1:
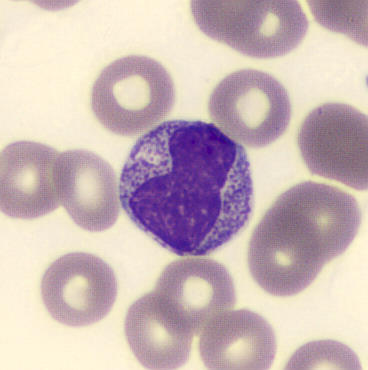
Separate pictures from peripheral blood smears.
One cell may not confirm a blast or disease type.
Metamyelocyte.
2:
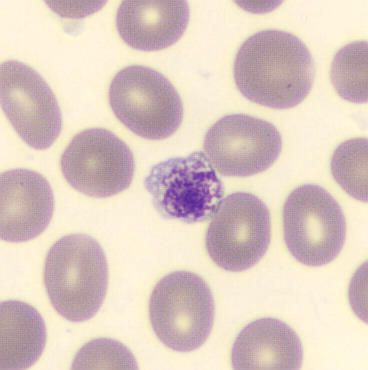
Giant platelet.